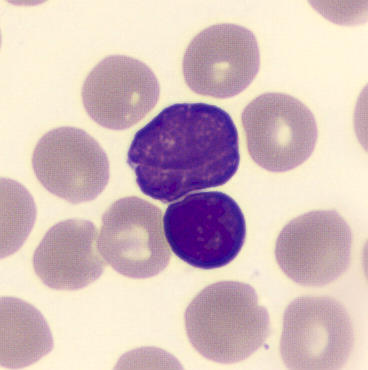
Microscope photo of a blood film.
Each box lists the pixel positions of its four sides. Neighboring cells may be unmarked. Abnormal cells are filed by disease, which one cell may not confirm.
left=119, top=85, right=235, bottom=188: follicular lymphoma cell
left=162, top=190, right=248, bottom=270: follicular lymphoma cell